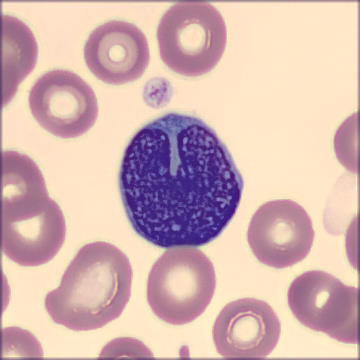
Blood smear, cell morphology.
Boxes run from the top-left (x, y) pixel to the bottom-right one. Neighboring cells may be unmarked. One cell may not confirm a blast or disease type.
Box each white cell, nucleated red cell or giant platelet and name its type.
Undifferentiated blast: (115, 112) to (246, 250)